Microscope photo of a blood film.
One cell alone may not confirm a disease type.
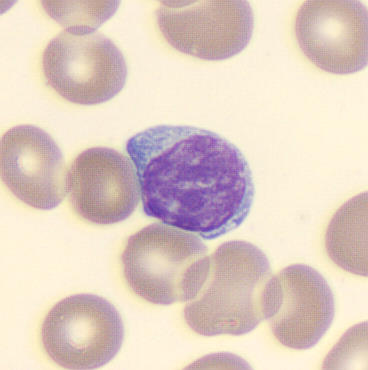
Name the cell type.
Chronic lymphocytic leukemia cell.